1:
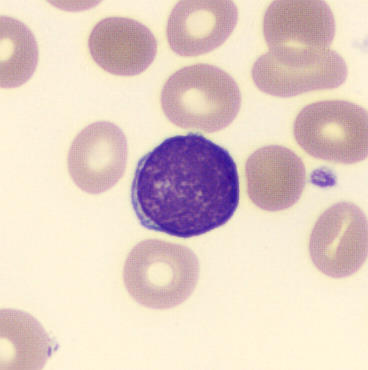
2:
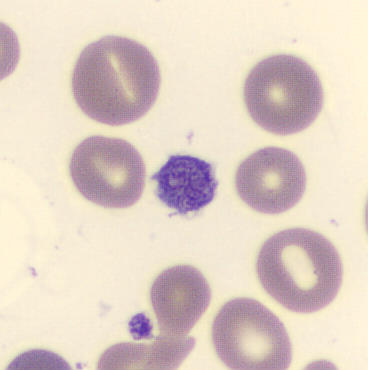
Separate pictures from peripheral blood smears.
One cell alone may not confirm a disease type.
1: mantle cell lymphoma cell
2: giant platelet